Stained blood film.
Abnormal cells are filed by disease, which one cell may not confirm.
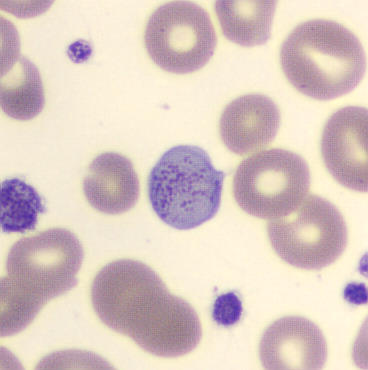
This is a giant platelet.